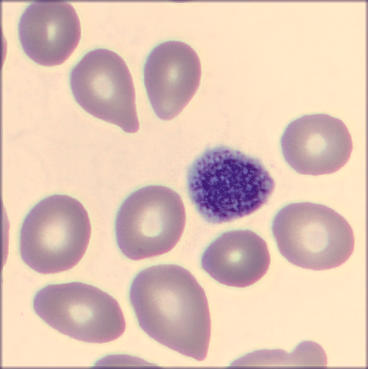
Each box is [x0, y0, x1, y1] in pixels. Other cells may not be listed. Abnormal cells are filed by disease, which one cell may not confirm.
Peripheral blood smear.
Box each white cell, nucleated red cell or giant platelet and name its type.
Giant platelet: [184, 144, 273, 224]